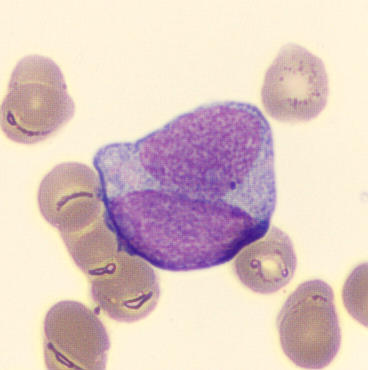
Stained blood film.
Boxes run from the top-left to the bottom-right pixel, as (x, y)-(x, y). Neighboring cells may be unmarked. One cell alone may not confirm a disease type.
(93, 99)-(282, 275): acute promyelocytic leukemia (AML-M3) cell